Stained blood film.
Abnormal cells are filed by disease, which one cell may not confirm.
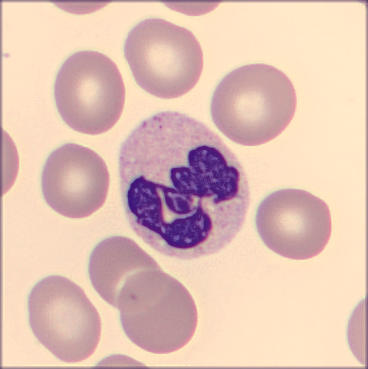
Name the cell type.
Neutrophil.